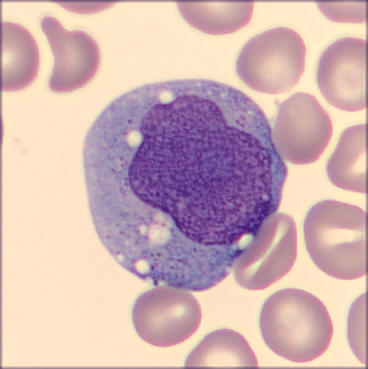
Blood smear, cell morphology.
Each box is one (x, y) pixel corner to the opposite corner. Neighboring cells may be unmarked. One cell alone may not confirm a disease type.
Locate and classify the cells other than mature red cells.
Monoblast: (80, 73) to (289, 289)